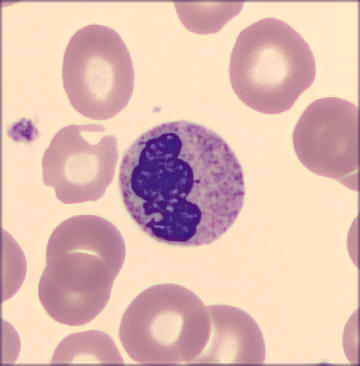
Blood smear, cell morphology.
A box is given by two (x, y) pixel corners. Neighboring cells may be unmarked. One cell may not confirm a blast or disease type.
Neutrophil: (118, 118)-(246, 248)